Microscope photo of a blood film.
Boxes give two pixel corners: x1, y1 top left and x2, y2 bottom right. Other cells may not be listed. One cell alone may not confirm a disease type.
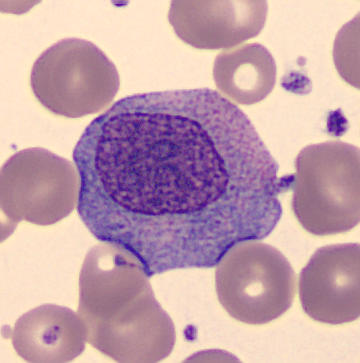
Monocyte: x1=70 y1=84 x2=284 y2=275